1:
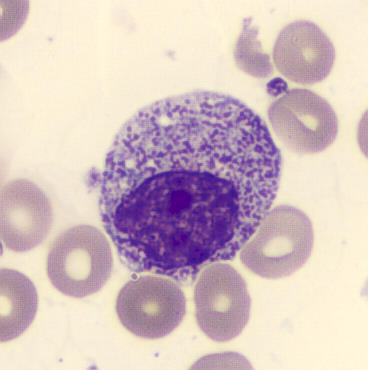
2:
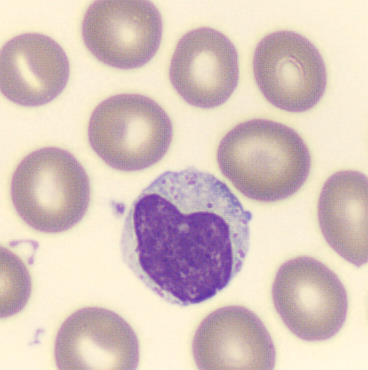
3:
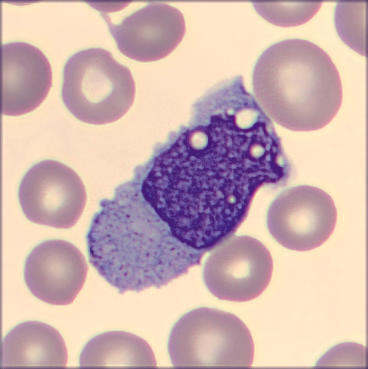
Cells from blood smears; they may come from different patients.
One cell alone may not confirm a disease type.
1: myelocyte
2: large granular lymphocyte
3: monocyte